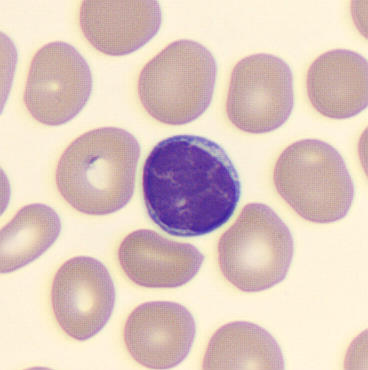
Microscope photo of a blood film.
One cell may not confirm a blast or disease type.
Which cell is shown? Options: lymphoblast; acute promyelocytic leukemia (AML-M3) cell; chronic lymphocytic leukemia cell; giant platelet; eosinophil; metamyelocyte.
Chronic lymphocytic leukemia cell.